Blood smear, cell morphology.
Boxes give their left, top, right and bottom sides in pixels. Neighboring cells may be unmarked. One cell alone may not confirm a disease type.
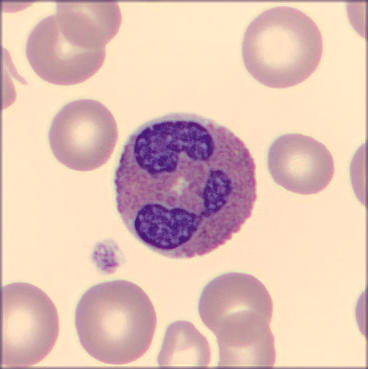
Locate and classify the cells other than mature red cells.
Eosinophil: left=112, top=111, right=258, bottom=261